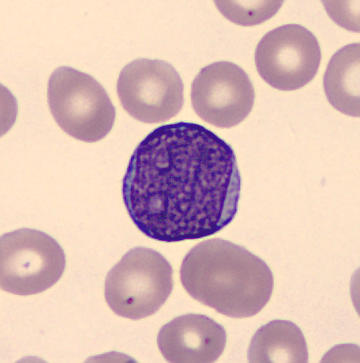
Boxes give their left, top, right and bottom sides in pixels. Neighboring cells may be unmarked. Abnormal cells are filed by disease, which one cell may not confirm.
Microscope photo of a blood film.
Lymphoblast: left=119, top=120, right=243, bottom=244